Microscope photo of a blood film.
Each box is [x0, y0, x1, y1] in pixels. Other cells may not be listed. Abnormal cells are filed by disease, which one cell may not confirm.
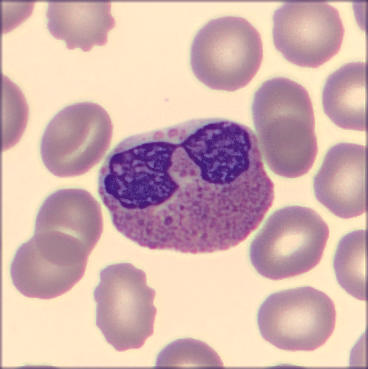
Eosinophil: [95, 116, 274, 257]